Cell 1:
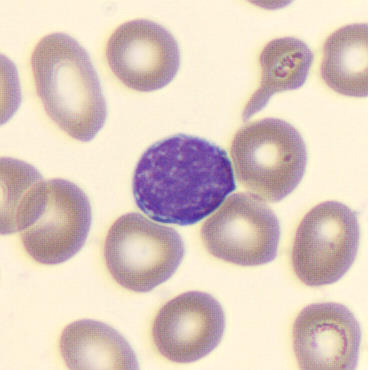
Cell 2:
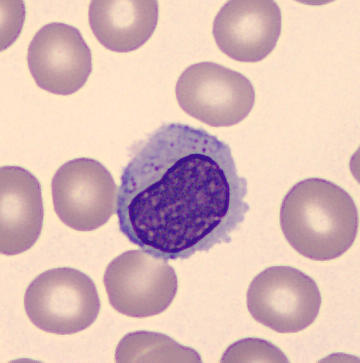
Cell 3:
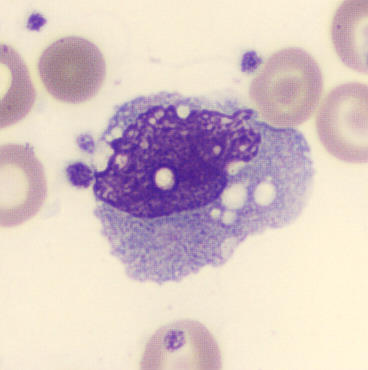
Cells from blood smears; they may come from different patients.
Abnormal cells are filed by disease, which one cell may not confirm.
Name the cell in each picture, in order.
Cell 1: chronic lymphocytic leukemia cell
Cell 2: large granular lymphocyte
Cell 3: monocyte